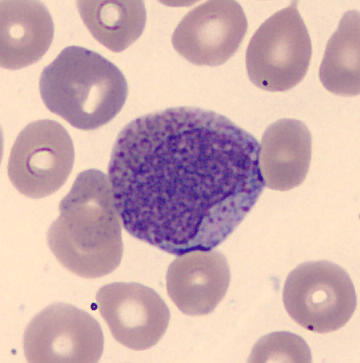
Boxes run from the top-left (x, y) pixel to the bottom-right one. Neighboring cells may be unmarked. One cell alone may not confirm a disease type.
Microscope photo of a blood film.
Myelocyte: (107, 104) to (264, 257)